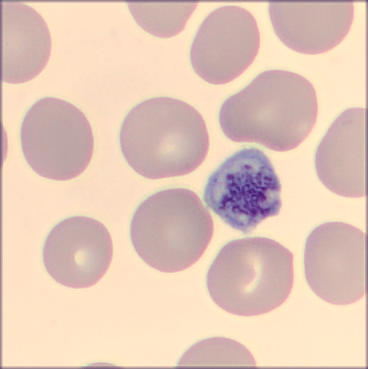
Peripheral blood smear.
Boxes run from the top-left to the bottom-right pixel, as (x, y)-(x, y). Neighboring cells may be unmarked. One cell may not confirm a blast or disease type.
(204, 147)-(284, 232): giant platelet